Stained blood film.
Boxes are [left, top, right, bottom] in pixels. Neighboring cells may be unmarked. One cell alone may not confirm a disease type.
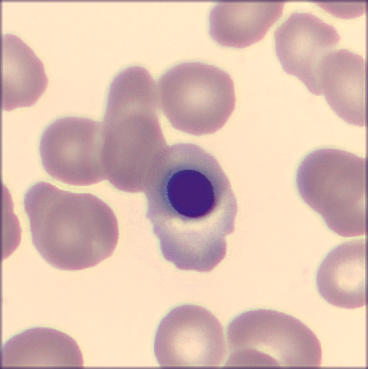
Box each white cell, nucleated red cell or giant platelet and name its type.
Erythroblast: [144, 141, 238, 271]